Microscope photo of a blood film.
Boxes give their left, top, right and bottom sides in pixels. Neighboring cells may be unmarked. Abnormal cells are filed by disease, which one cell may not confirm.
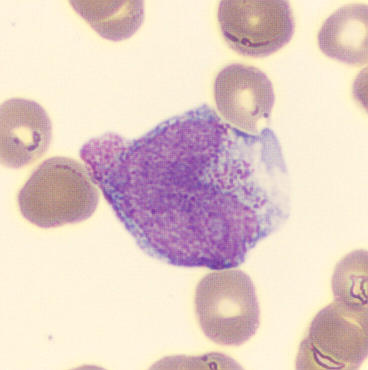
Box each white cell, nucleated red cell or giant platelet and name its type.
Acute promyelocytic leukemia (AML-M3) cell: left=82, top=102, right=297, bottom=273